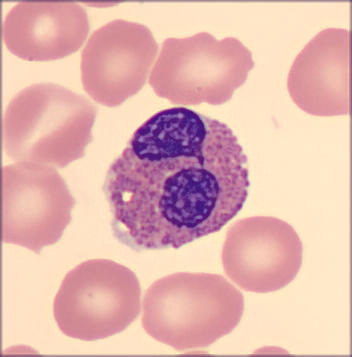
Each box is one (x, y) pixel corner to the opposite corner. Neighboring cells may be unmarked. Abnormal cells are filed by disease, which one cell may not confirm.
Blood smear, cell morphology.
Eosinophil: (104, 104) to (250, 251)